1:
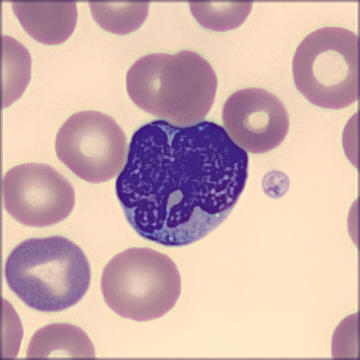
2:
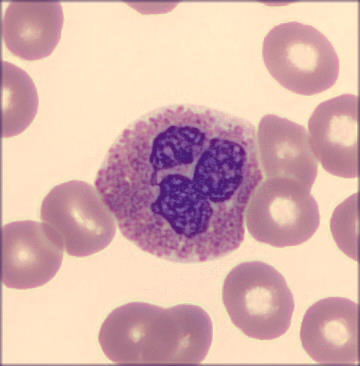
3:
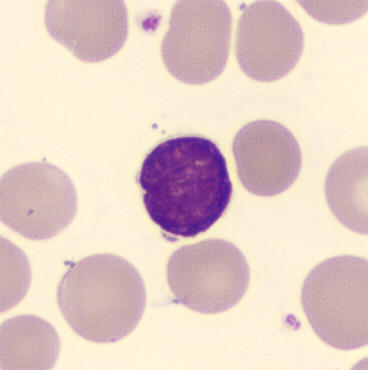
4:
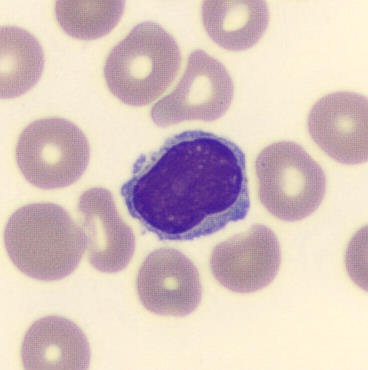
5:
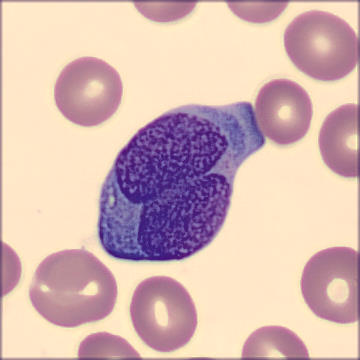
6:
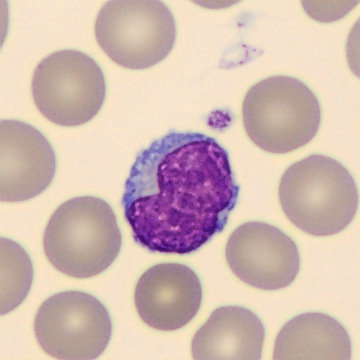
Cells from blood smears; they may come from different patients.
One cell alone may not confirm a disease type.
1: undifferentiated blast
2: eosinophil
3: Sézary cell
4: lymphocyte
5: acute promyelocytic leukemia (AML-M3) cell
6: chronic lymphocytic leukemia cell